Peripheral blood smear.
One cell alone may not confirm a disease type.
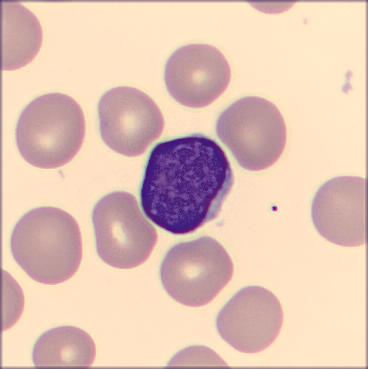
The cell is a follicular lymphoma cell.